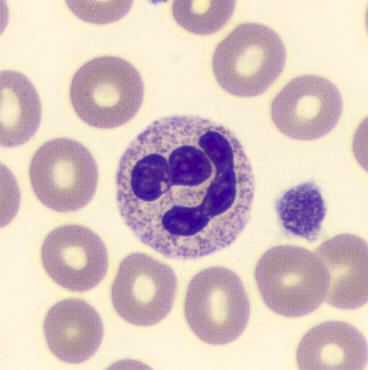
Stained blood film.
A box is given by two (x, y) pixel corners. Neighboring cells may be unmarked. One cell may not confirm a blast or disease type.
(113, 112)-(258, 263): neutrophil